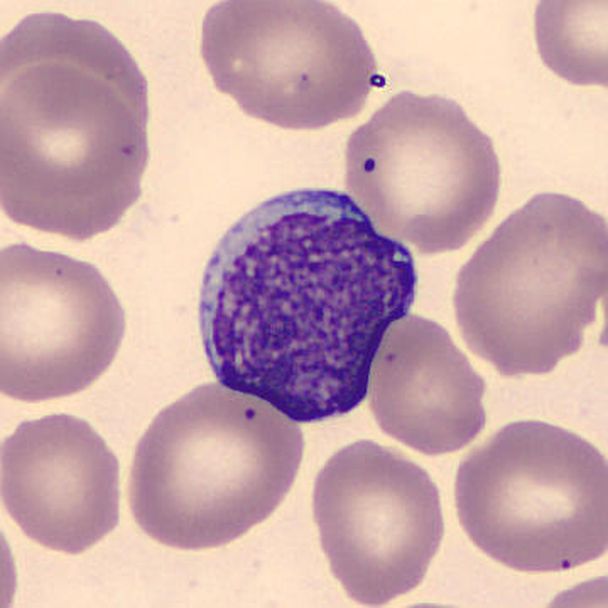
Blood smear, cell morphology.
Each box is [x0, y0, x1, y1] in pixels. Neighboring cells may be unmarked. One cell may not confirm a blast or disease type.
[196, 185, 419, 427]: myeloblast